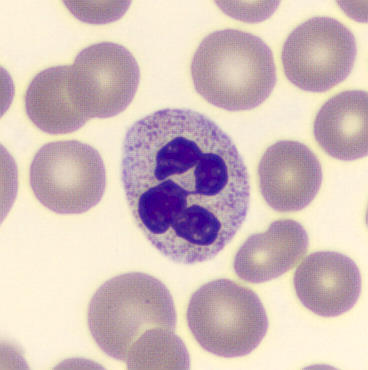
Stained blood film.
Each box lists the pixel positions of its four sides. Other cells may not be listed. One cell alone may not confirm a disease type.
Neutrophil: left=119, top=106, right=254, bottom=266